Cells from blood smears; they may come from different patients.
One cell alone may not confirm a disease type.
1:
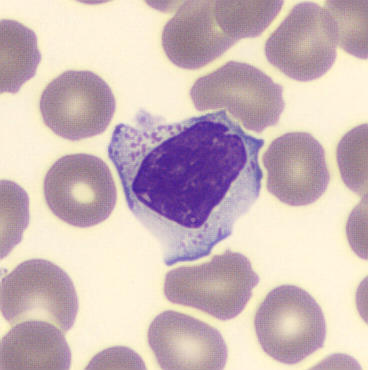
Large granular lymphocyte.
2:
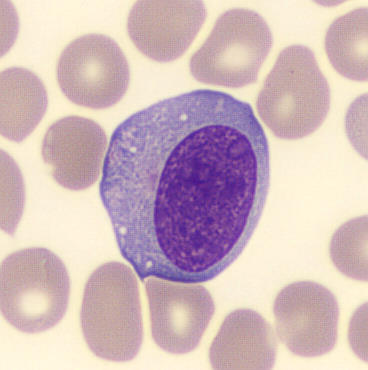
Hyperbasophilic/activated lymphocyte.
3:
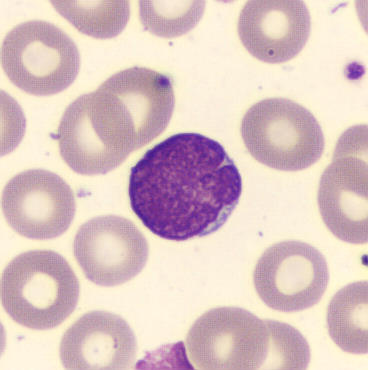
Mantle cell lymphoma cell.
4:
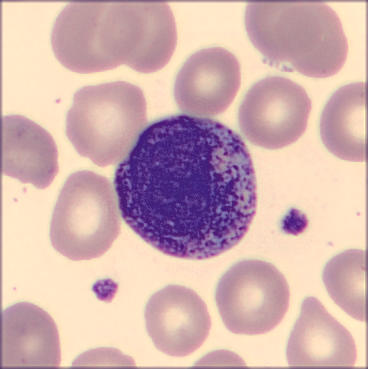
Myelocyte.
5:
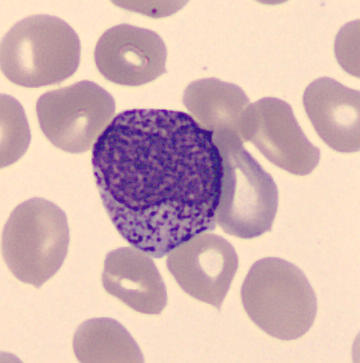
Myelocyte.
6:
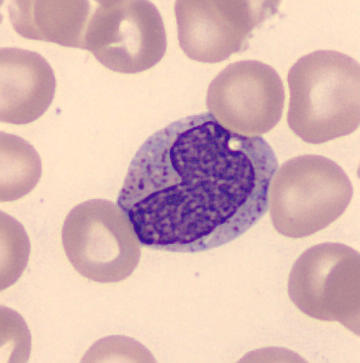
Metamyelocyte.